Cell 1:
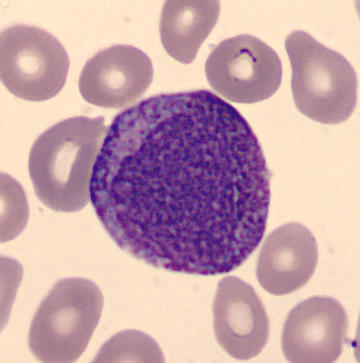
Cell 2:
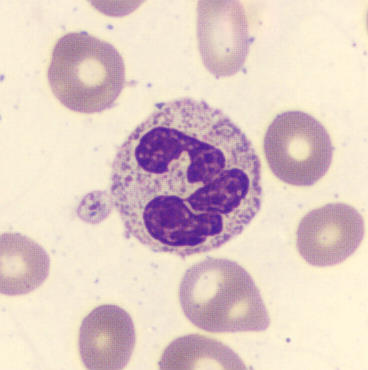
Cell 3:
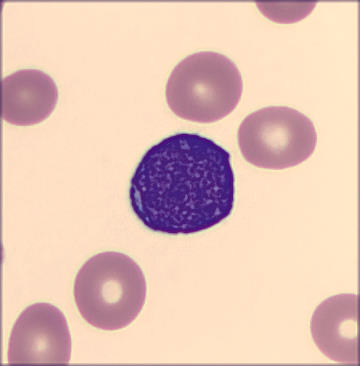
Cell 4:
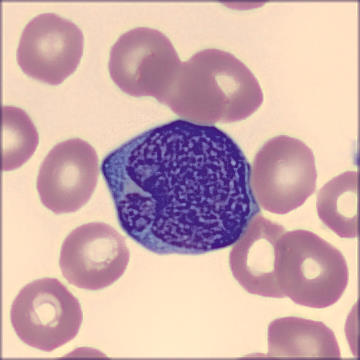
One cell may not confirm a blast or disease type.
Cells from blood smears; they may come from different patients.
Cell 1: promyelocyte
Cell 2: neutrophil
Cell 3: lymphoblast
Cell 4: undifferentiated blast